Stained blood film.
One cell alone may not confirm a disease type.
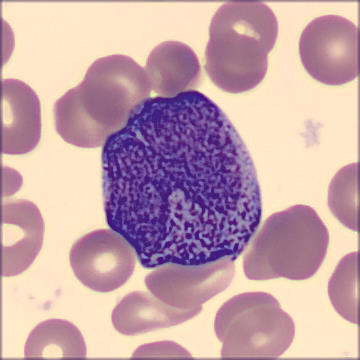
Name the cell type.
Acute promyelocytic leukemia (AML-M3) cell.